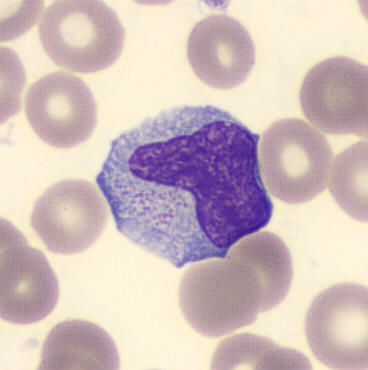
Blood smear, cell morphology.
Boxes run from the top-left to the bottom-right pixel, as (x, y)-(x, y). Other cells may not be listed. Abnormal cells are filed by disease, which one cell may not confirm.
Hyperbasophilic/activated lymphocyte: (94, 98)-(270, 269)